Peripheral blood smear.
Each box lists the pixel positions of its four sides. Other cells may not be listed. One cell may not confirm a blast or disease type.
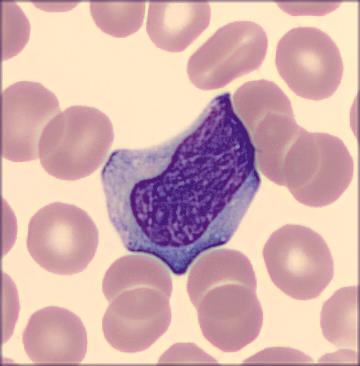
Hyperbasophilic/activated lymphocyte: left=100, top=98, right=262, bottom=275